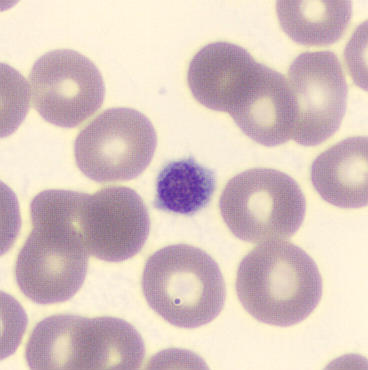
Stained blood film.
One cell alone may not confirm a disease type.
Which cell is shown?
Giant platelet.